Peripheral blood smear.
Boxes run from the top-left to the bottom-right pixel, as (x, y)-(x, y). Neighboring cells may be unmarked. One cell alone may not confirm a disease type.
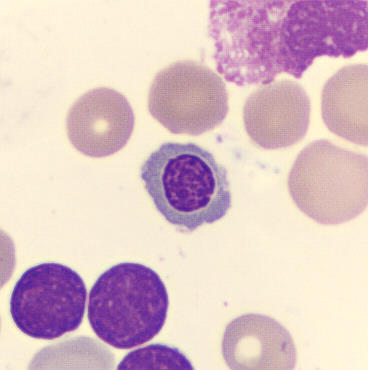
(141, 137)-(232, 233): erythroblast
(200, 0)-(368, 65): monocyte